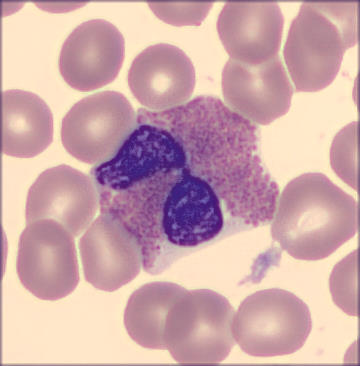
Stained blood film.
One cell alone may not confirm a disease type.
Eosinophil.